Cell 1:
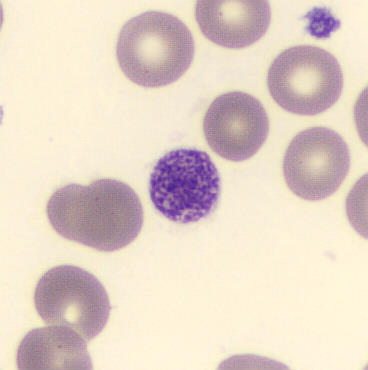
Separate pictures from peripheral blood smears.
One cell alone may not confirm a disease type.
Giant platelet.
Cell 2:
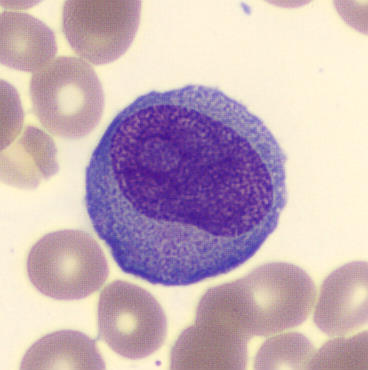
Monoblast.